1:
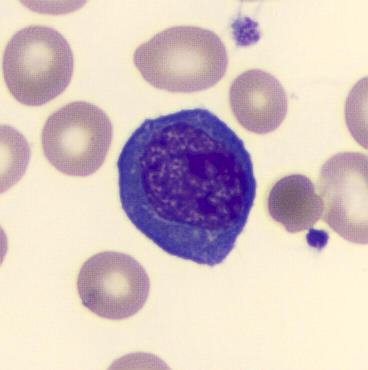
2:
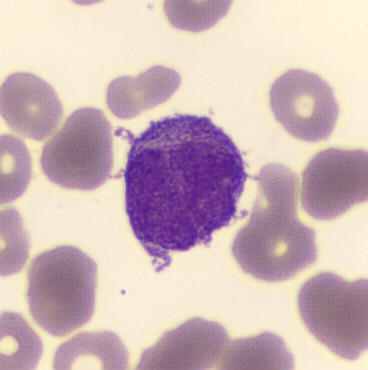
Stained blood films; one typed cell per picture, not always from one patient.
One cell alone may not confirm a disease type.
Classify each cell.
1: hyperbasophilic/activated lymphocyte
2: acute promyelocytic leukemia (AML-M3) cell